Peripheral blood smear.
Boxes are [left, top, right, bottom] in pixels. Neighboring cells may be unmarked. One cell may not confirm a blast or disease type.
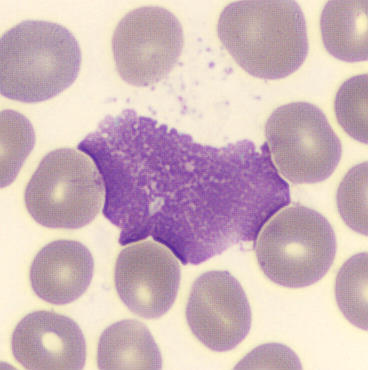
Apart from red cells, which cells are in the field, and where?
Lysed cell: [79, 115, 289, 267]